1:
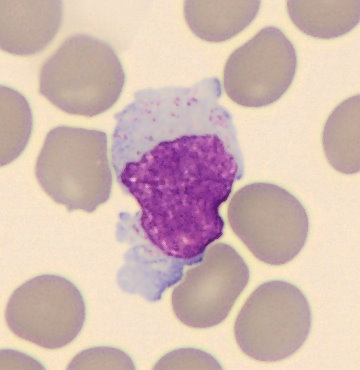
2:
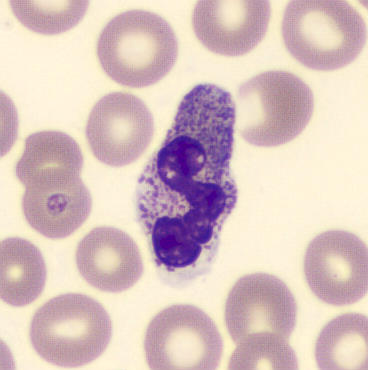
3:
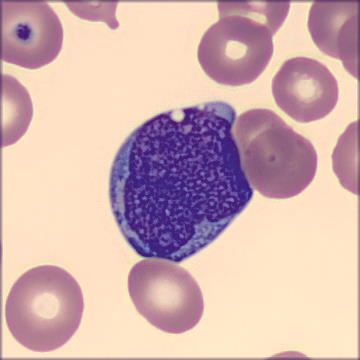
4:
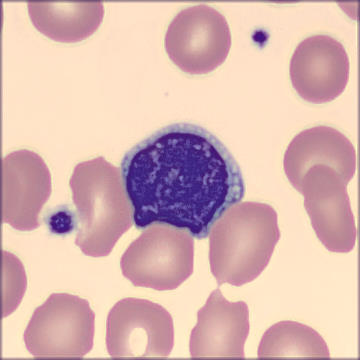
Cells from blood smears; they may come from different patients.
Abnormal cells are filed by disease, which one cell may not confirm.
1: chronic lymphocytic leukemia cell
2: neutrophil
3: myeloblast
4: chronic lymphocytic leukemia cell